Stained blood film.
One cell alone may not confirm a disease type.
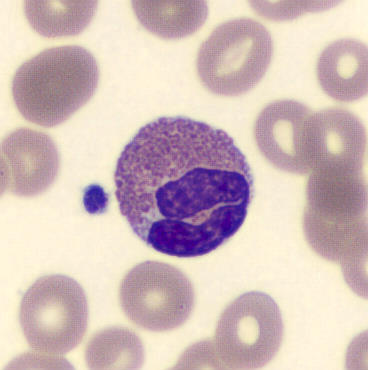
This is an eosinophil.